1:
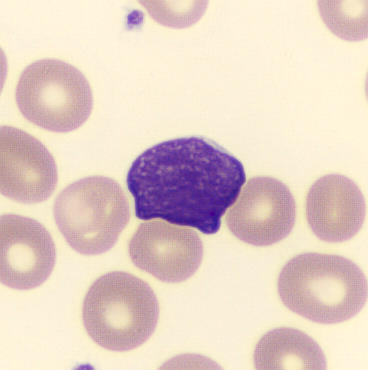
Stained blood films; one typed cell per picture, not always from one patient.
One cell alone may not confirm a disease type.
Mantle cell lymphoma cell.
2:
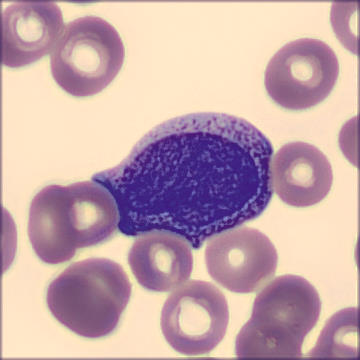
Acute promyelocytic leukemia (AML-M3) cell.
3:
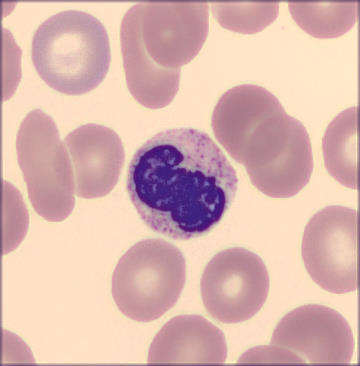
Neutrophil.